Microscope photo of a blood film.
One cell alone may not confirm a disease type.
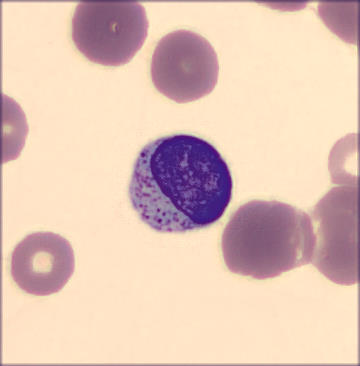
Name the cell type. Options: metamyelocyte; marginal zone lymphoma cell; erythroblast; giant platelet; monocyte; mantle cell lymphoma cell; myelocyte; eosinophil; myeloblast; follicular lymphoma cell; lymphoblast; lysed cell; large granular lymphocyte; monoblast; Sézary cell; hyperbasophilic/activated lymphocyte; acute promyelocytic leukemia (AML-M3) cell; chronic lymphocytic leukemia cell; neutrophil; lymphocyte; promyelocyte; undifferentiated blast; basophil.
Large granular lymphocyte.